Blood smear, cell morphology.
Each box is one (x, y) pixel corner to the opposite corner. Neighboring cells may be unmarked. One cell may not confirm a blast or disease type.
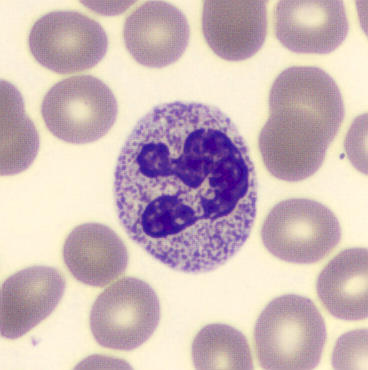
Neutrophil: (111, 98) to (261, 276)